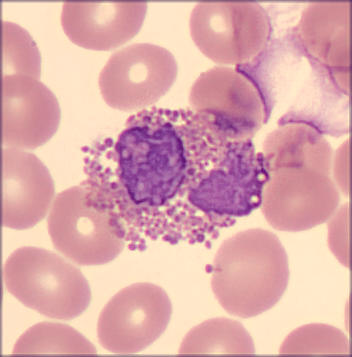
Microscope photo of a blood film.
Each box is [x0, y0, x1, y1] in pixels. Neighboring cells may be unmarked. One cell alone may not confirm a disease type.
Eosinophil: [83, 102, 262, 249]